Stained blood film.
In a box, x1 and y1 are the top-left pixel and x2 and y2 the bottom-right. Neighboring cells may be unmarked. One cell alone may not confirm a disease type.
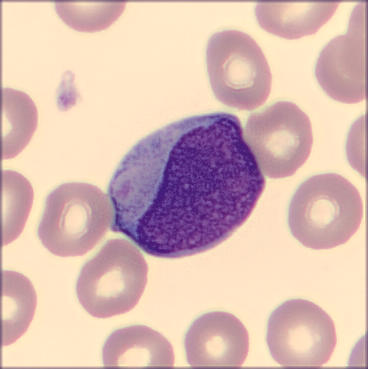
Myeloblast: x1=106 y1=111 x2=266 y2=260